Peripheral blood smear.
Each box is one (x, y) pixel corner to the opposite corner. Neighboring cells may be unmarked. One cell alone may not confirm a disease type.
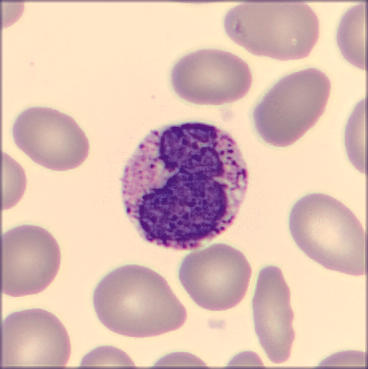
(119, 120) to (249, 251): basophil